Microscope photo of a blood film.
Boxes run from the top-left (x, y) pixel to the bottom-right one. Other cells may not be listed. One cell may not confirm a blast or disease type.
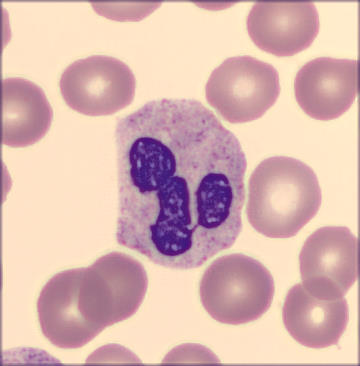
Neutrophil: (110, 97) to (247, 270)